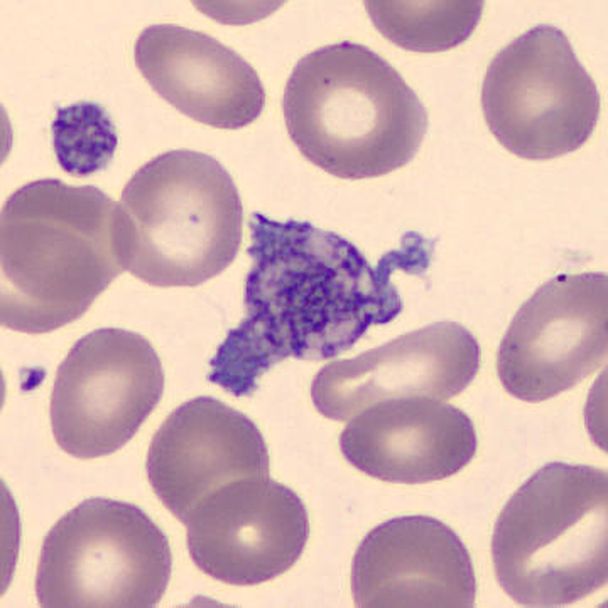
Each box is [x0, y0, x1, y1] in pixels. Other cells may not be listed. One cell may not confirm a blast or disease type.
Microscope photo of a blood film.
[216, 209, 405, 370]: giant platelet